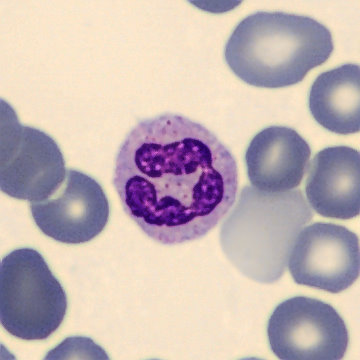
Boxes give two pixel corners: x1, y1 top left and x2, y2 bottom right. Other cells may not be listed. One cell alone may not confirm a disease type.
Peripheral blood smear.
Neutrophil: x1=111 y1=110 x2=241 y2=247